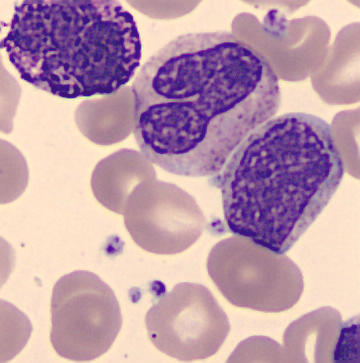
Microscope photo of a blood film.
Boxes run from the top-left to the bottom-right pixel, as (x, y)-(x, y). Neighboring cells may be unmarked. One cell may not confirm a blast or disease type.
3 cells are marked: basophil (1), neutrophil (1) and myelocyte (1).
(0, 0)-(140, 104): basophil
(144, 31)-(258, 159): neutrophil
(220, 114)-(343, 254): myelocyte